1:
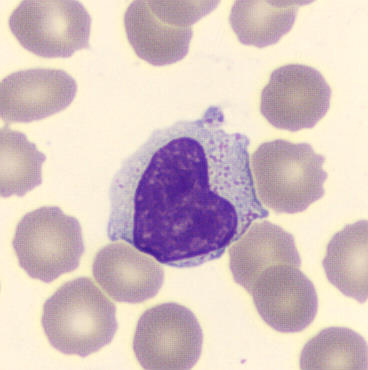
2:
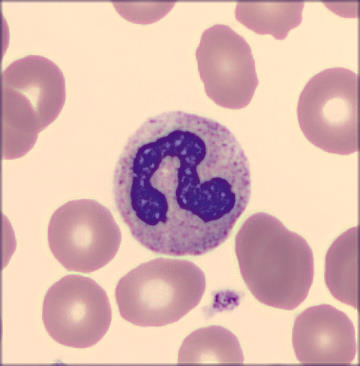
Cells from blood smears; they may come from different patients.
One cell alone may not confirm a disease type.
1: large granular lymphocyte
2: neutrophil